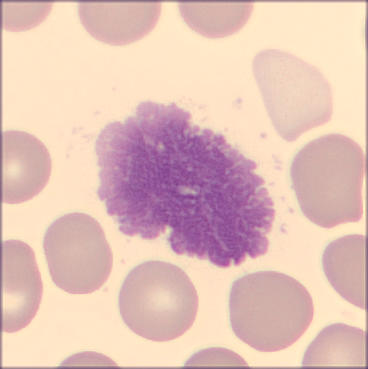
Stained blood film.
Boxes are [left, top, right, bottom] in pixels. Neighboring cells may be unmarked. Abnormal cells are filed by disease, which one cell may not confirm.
Lysed cell: [95, 102, 273, 268]